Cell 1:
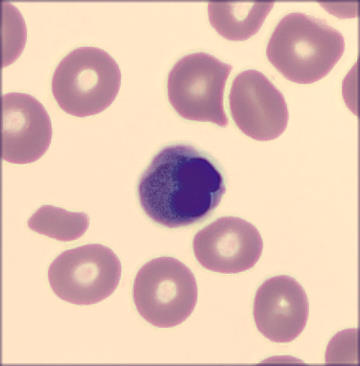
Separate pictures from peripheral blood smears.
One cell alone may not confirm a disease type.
Erythroblast.
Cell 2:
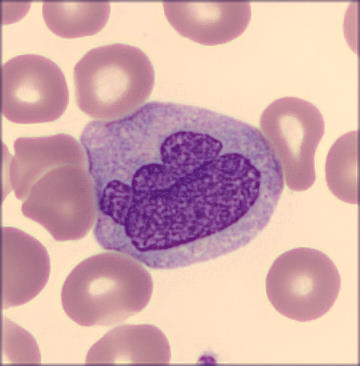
Monocyte.
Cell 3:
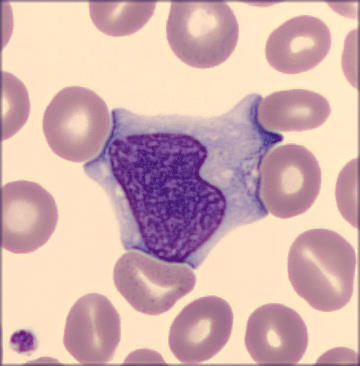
Hyperbasophilic/activated lymphocyte.
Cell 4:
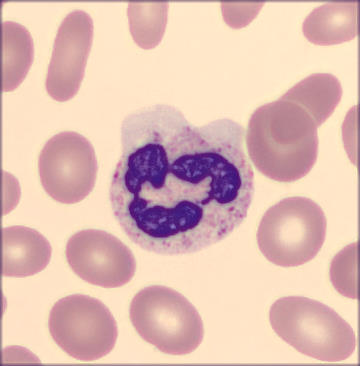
Neutrophil.